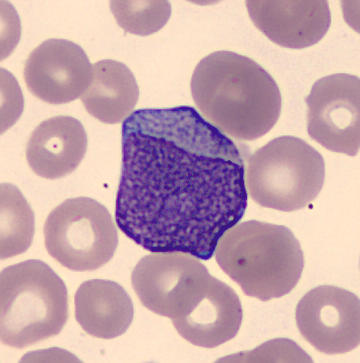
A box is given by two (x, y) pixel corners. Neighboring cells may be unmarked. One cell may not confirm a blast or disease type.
Blood smear, cell morphology.
(114, 103)-(249, 260): myeloblast